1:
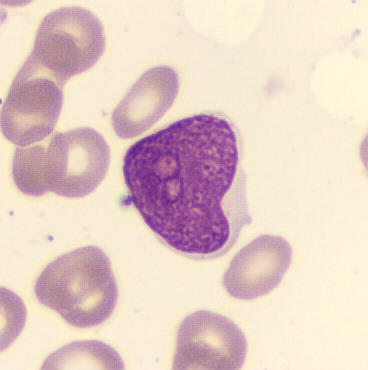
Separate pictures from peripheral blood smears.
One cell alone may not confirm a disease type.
Lymphoblast.
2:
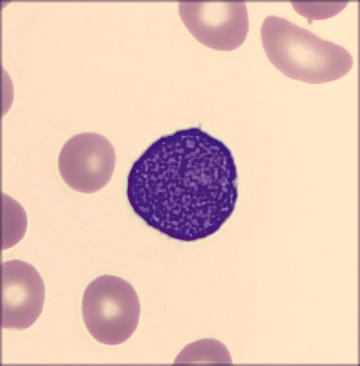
Lymphoblast.
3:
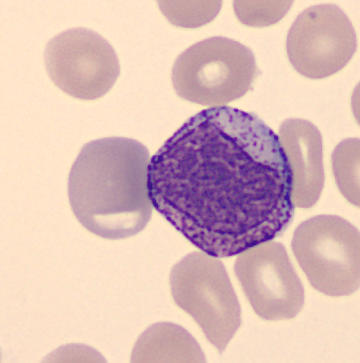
Myelocyte.
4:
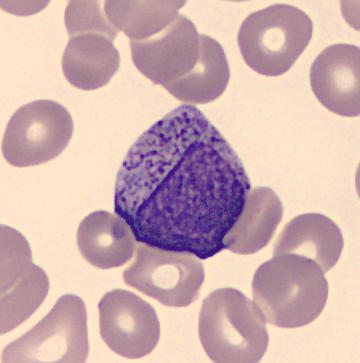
Myelocyte.